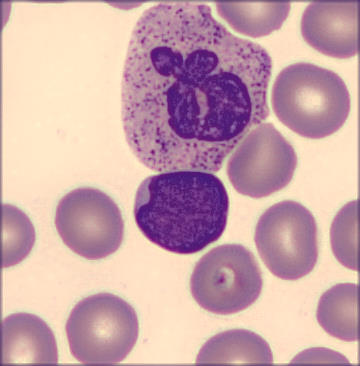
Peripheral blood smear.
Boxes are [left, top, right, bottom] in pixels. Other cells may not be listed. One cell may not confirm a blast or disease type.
Neutrophil: [96, 4, 276, 158]
Follicular lymphoma cell: [131, 168, 229, 254]